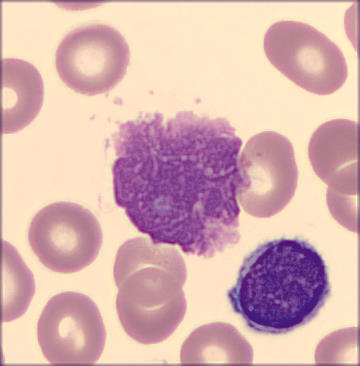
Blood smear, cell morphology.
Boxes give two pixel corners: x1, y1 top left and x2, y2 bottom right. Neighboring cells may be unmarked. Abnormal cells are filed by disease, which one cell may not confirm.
Lysed cell: x1=111 y1=116 x2=237 y2=234
Chronic lymphocytic leukemia cell: x1=228 y1=234 x2=329 y2=334